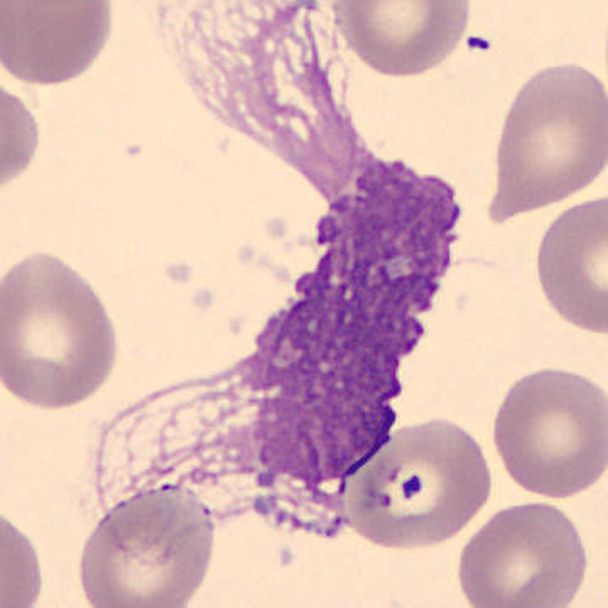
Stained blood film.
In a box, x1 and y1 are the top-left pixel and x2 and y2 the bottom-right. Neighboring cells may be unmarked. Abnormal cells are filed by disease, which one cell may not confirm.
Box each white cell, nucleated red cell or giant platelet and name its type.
Lysed cell: x1=139 y1=97 x2=479 y2=505